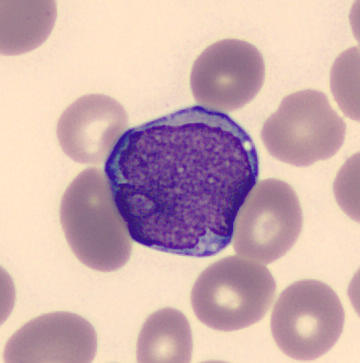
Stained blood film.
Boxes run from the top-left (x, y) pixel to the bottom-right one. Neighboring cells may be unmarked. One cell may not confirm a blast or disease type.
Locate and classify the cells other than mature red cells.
Undifferentiated blast: (103, 102) to (258, 258)